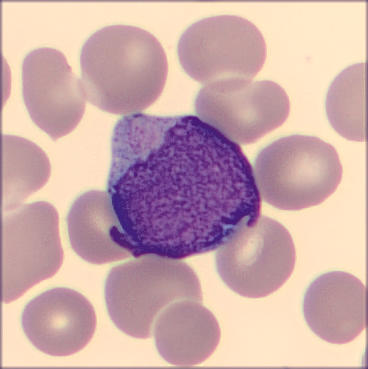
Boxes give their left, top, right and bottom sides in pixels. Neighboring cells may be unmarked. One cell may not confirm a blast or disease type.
Microscope photo of a blood film.
Myeloblast: left=103, top=112, right=259, bottom=261